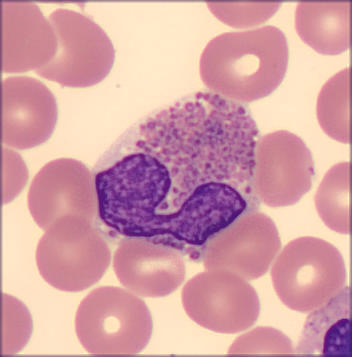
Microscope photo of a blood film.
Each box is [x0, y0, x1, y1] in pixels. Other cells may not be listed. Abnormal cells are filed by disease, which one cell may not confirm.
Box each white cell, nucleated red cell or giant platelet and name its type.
Eosinophil: [91, 90, 260, 257]
Eosinophil: [294, 284, 352, 356]